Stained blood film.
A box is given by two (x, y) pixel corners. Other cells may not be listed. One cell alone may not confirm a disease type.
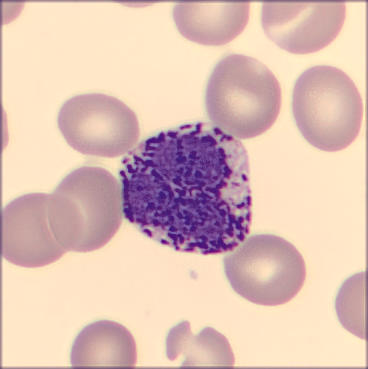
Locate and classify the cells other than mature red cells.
Basophil: (118, 119)-(253, 257)